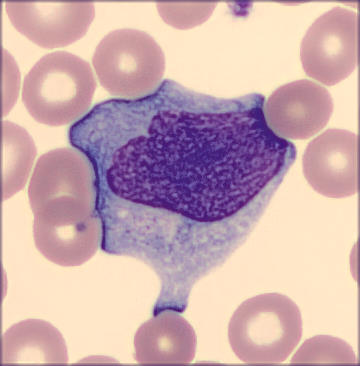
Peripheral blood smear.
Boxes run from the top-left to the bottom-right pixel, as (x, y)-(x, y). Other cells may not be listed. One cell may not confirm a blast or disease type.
Hyperbasophilic/activated lymphocyte: (72, 78)-(295, 308)